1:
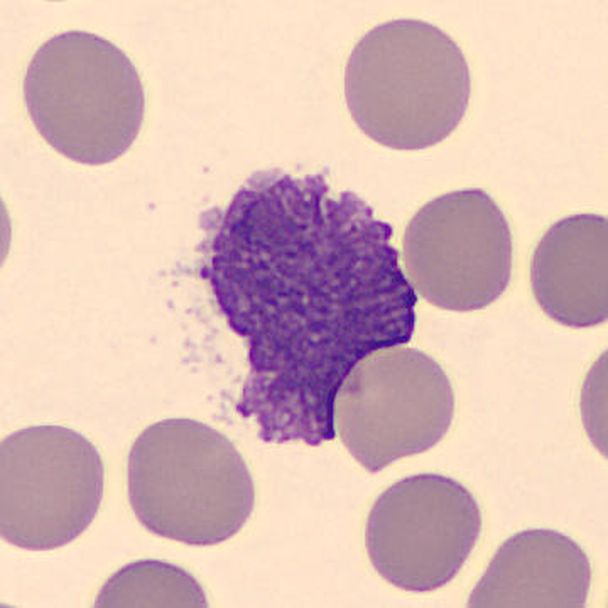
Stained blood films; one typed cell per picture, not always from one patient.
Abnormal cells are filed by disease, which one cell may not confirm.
Lysed cell.
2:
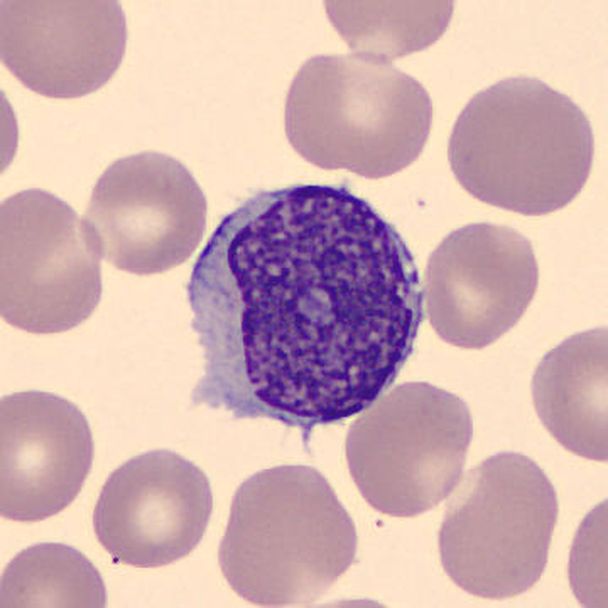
Lymphocyte.
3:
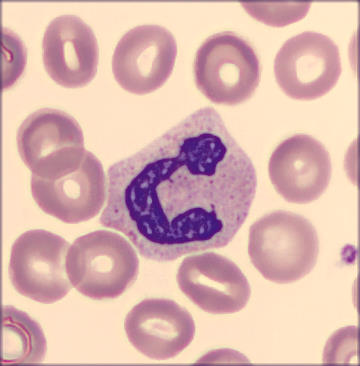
Neutrophil.
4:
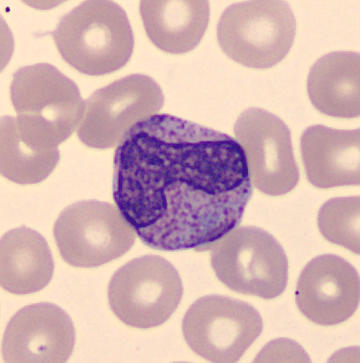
Metamyelocyte.